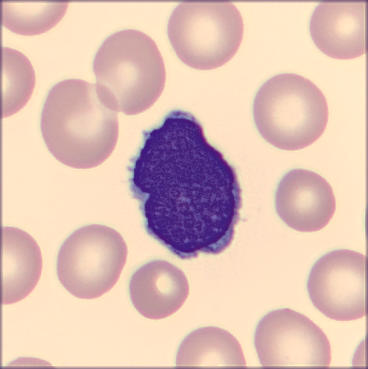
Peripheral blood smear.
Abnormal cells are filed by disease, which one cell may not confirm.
This is a Sézary cell.